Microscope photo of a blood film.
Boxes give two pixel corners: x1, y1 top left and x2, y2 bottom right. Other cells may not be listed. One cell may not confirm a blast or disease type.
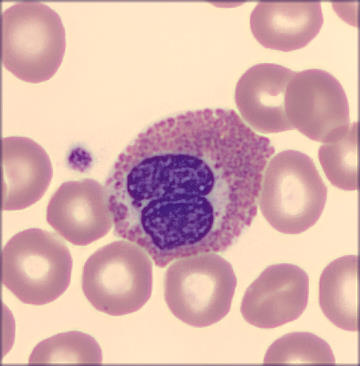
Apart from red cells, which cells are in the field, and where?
Eosinophil: x1=102 y1=106 x2=272 y2=267